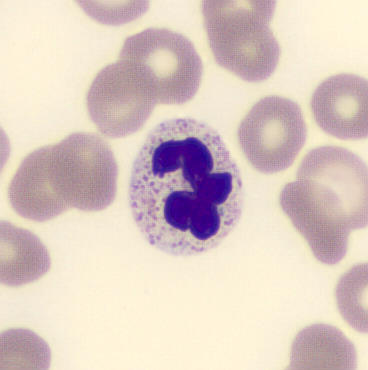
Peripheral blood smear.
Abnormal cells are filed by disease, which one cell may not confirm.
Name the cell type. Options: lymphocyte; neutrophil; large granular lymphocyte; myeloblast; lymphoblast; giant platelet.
Neutrophil.